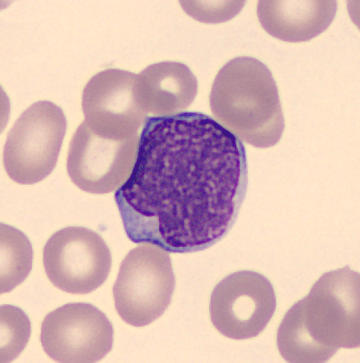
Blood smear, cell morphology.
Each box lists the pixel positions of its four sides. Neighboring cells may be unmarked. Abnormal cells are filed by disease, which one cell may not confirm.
left=113, top=110, right=250, bottom=256: lymphoblast